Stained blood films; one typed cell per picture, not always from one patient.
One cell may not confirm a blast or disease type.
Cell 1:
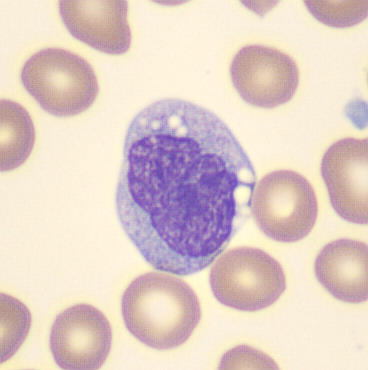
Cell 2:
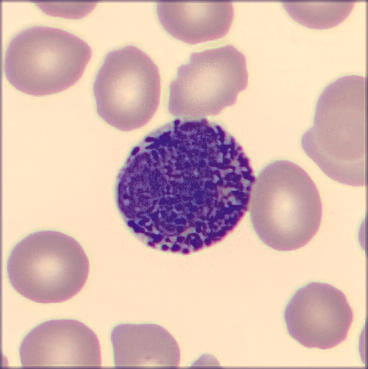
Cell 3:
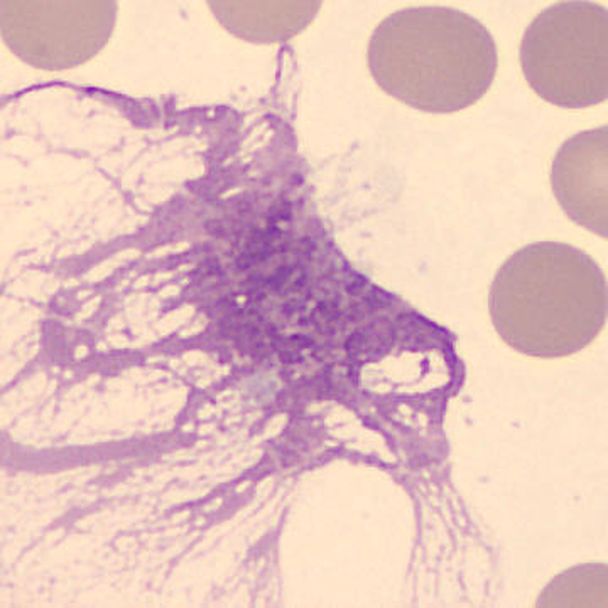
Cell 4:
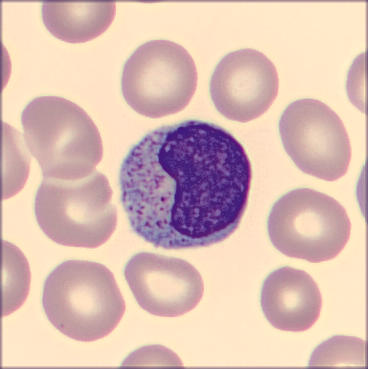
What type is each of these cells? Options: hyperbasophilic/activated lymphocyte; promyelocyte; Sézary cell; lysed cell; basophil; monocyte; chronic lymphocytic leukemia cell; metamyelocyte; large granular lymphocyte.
Cell 1: monocyte
Cell 2: basophil
Cell 3: lysed cell
Cell 4: large granular lymphocyte